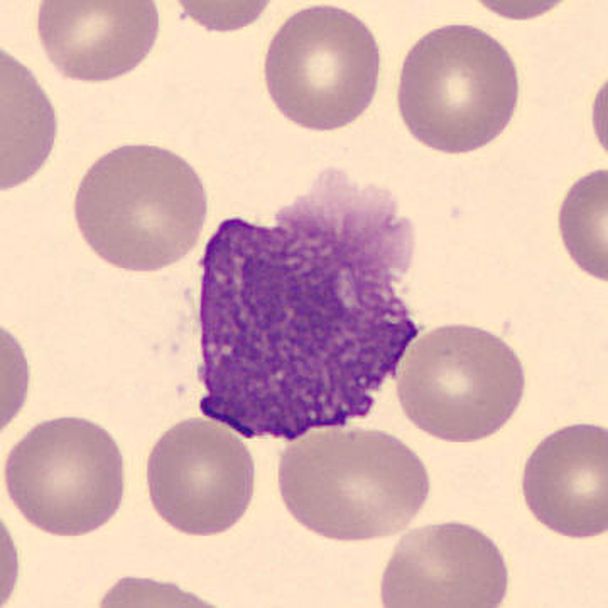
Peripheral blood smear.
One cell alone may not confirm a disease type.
Cell type: lysed cell.